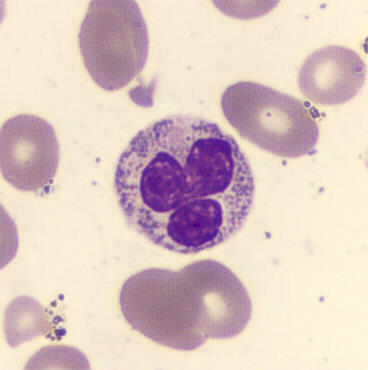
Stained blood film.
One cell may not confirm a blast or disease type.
Neutrophil.